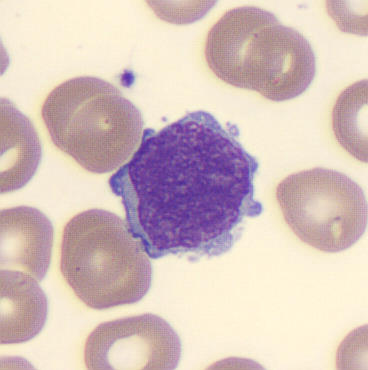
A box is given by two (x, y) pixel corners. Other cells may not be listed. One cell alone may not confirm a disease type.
Blood smear, cell morphology.
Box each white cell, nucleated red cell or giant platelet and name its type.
Marginal zone lymphoma cell: (110, 109)-(264, 263)